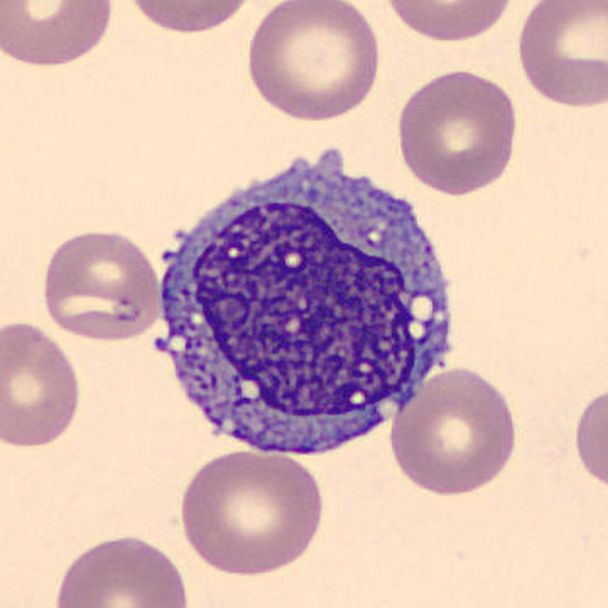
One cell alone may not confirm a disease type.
Stained blood film.
The cell is a monoblast.